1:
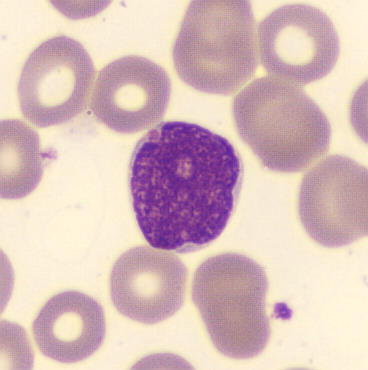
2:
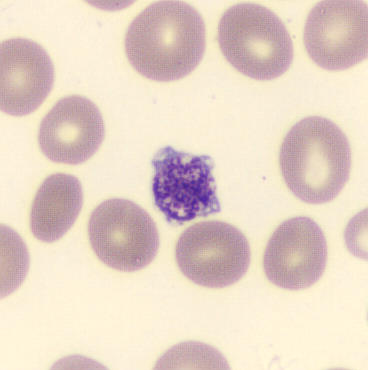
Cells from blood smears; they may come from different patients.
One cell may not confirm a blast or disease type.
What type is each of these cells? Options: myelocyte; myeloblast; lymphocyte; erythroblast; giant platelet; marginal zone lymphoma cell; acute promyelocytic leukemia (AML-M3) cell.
1: myeloblast
2: giant platelet